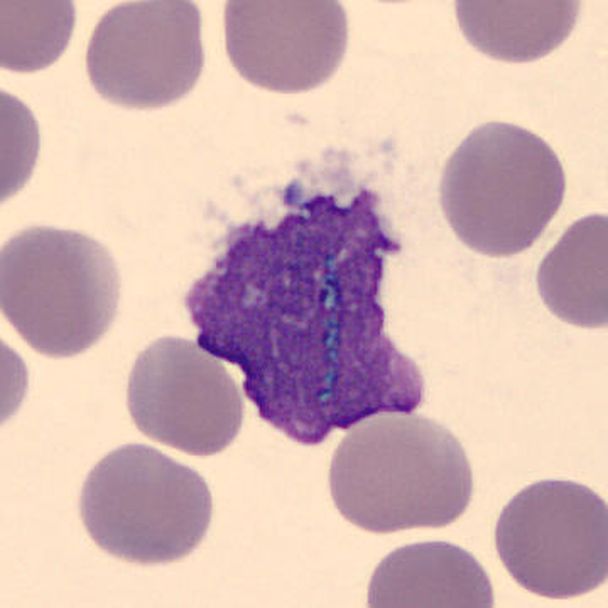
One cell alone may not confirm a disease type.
Blood smear, cell morphology.
The cell is a lysed cell.